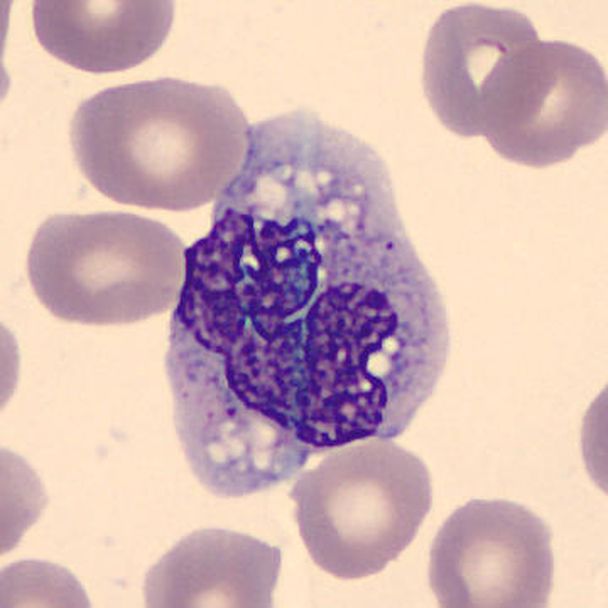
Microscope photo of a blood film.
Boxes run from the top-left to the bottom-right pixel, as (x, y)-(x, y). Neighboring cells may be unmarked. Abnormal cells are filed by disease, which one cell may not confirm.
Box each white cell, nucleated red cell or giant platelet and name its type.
Monocyte: (150, 100)-(441, 497)